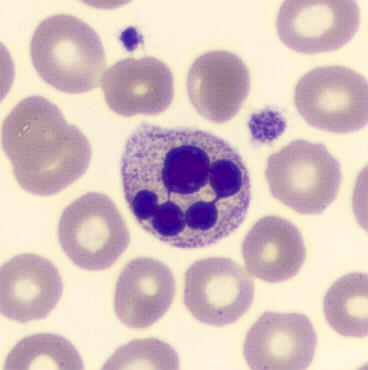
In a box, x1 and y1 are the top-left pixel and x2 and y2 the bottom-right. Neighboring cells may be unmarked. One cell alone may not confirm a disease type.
Blood smear, cell morphology.
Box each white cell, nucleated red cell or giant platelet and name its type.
Neutrophil: x1=119 y1=122 x2=255 y2=252